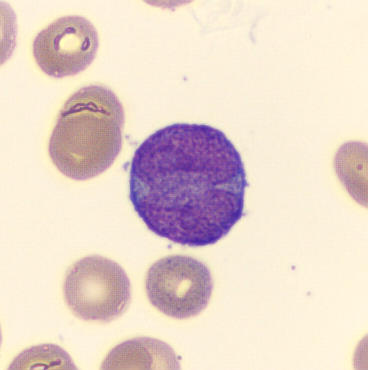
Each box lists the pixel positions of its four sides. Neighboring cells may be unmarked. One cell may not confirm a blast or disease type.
Microscope photo of a blood film.
Acute promyelocytic leukemia (AML-M3) cell: left=126, top=118, right=252, bottom=250